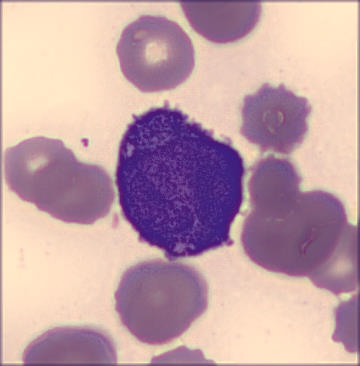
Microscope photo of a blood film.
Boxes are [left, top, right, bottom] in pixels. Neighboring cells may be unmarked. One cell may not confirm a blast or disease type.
Acute promyelocytic leukemia (AML-M3) cell: [113, 103, 244, 261]